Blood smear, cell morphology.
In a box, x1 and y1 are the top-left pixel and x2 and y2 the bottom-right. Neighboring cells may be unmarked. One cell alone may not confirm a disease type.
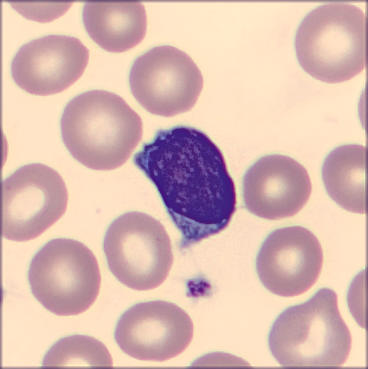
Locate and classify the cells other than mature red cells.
Lymphocyte: x1=135 y1=122 x2=237 y2=246